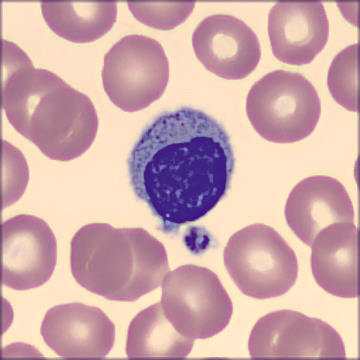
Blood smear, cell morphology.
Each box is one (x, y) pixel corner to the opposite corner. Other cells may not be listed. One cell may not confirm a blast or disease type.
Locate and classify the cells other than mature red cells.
Large granular lymphocyte: (126, 104) to (236, 230)